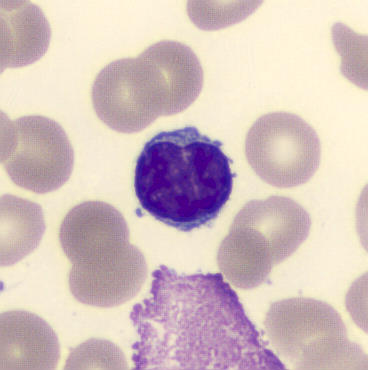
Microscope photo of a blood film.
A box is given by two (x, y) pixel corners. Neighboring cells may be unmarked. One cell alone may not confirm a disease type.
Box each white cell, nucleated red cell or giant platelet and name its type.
Lysed cell: (128, 273)-(264, 370)
Chronic lymphocytic leukemia cell: (132, 122)-(236, 233)